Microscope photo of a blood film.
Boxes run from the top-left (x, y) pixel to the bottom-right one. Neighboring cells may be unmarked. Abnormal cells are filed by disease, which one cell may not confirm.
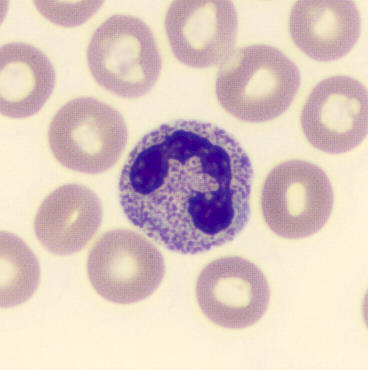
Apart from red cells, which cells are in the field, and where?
Neutrophil: (117, 116) to (257, 258)